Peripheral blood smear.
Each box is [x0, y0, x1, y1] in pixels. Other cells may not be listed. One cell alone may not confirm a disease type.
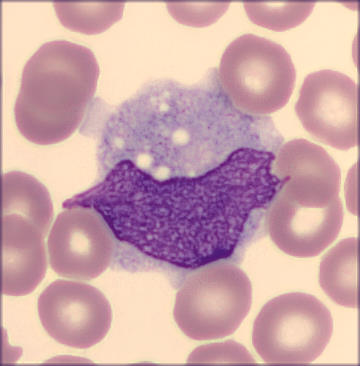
Monocyte: [87, 74, 280, 282]